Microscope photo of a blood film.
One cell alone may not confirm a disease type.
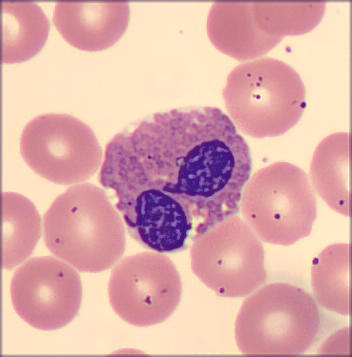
The cell is an eosinophil.